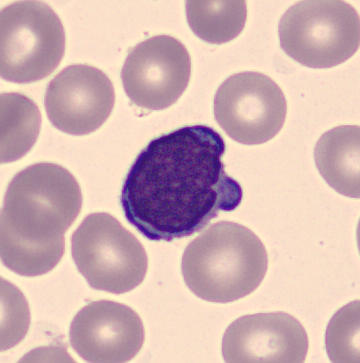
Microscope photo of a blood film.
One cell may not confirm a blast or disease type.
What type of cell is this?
Sézary cell.